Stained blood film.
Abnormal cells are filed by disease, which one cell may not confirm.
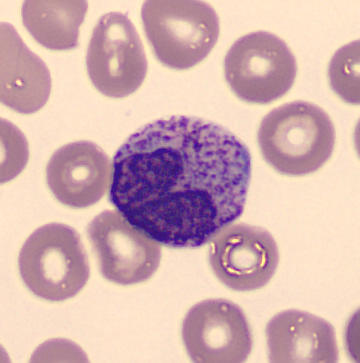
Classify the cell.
The cell is a metamyelocyte.